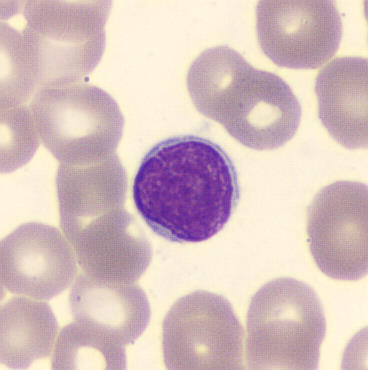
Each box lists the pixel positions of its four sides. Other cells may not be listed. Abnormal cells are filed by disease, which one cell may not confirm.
Stained blood film.
Sézary cell: left=131, top=132, right=242, bottom=245